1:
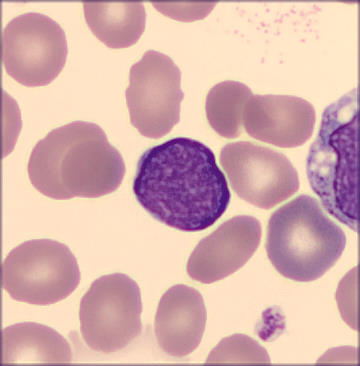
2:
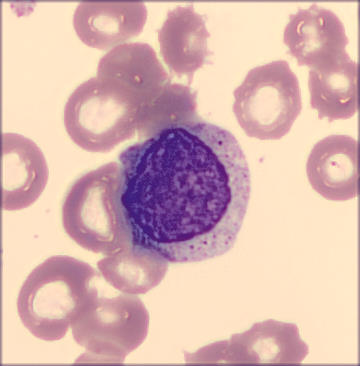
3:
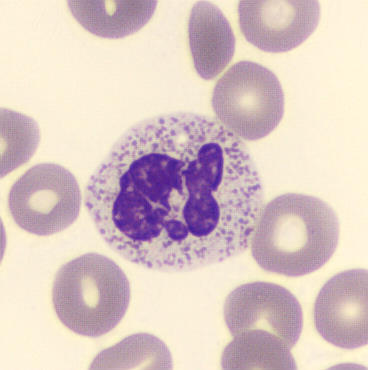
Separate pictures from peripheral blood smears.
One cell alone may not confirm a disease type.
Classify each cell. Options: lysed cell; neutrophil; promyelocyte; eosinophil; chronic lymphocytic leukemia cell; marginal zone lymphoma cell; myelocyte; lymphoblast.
1: lymphoblast
2: myelocyte
3: neutrophil